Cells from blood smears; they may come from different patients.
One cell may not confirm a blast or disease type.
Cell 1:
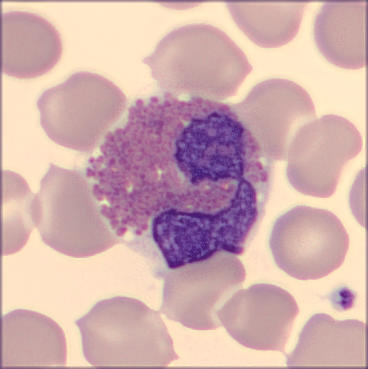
Eosinophil.
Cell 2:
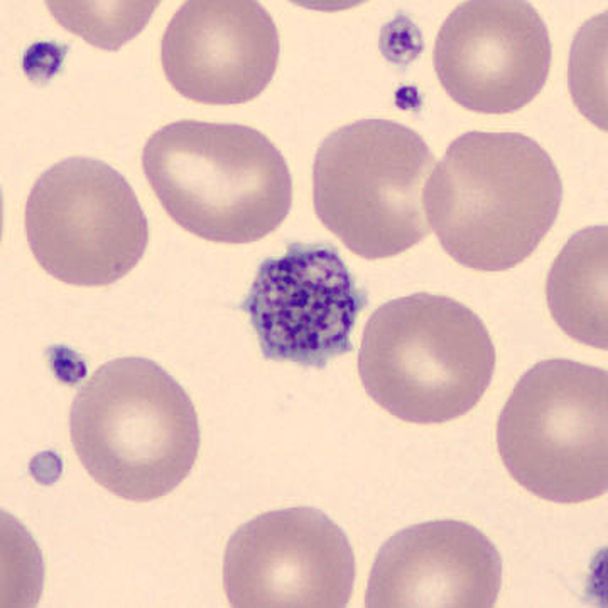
Giant platelet.